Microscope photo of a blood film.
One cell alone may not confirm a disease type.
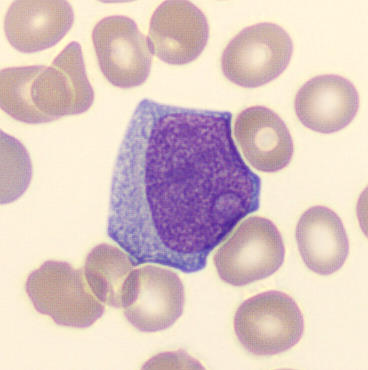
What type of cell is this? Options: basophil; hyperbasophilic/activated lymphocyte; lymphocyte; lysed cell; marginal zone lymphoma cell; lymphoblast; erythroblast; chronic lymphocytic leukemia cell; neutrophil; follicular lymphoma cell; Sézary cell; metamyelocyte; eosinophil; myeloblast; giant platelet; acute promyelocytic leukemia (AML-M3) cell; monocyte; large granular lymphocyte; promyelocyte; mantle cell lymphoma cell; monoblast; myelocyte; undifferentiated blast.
This is a monoblast.